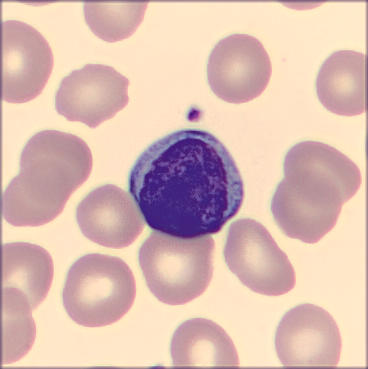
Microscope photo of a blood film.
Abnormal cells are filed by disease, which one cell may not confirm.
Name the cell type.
The cell is a chronic lymphocytic leukemia cell.